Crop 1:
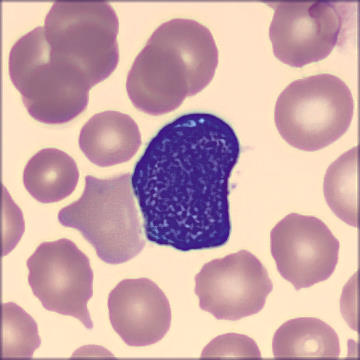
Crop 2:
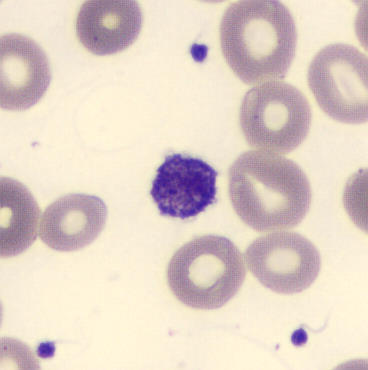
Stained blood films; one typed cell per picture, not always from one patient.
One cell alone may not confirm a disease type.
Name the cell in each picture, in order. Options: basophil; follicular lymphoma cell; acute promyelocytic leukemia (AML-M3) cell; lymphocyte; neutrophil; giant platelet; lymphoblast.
Crop 1: lymphoblast
Crop 2: giant platelet